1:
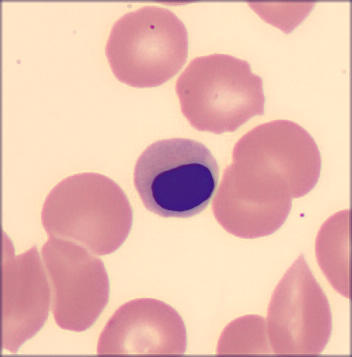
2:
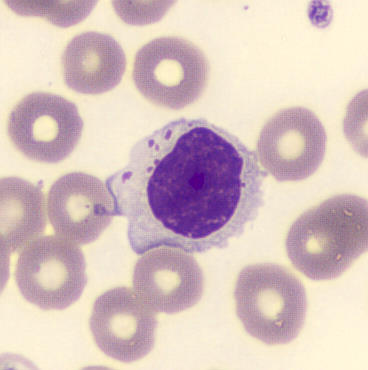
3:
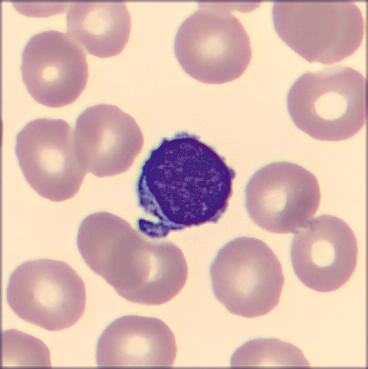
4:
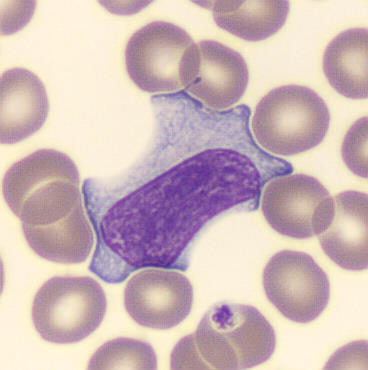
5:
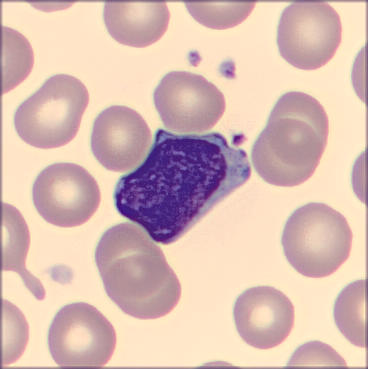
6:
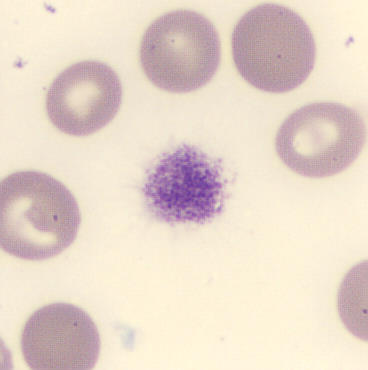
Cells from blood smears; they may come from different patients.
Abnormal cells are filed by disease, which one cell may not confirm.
1: erythroblast
2: large granular lymphocyte
3: lymphocyte
4: hyperbasophilic/activated lymphocyte
5: chronic lymphocytic leukemia cell
6: giant platelet